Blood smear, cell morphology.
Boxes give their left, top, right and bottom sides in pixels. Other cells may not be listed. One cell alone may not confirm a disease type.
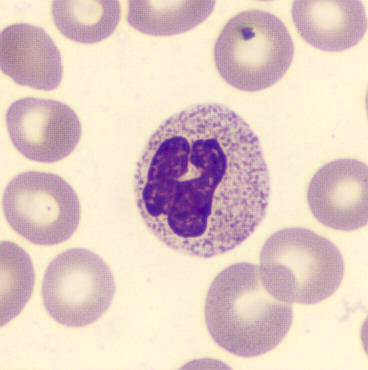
left=130, top=101, right=272, bottom=261: neutrophil